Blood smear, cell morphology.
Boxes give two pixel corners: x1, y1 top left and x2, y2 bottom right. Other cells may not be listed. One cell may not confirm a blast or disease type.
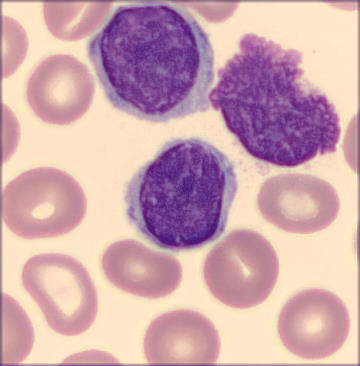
x1=85 y1=5 x2=216 y2=125: chronic lymphocytic leukemia cell
x1=124 y1=135 x2=239 y2=250: chronic lymphocytic leukemia cell
x1=216 y1=40 x2=342 y2=168: lysed cell
3 cells are marked: chronic lymphocytic leukemia cell (2) and lysed cell (1).